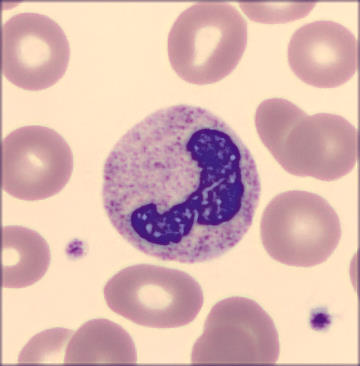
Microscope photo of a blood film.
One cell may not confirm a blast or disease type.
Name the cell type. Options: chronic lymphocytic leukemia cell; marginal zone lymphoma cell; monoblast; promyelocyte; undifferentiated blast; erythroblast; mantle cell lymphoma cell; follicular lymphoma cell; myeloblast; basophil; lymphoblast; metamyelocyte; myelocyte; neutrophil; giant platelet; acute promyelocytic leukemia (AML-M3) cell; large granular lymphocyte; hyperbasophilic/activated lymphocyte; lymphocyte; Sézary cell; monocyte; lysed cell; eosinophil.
Neutrophil.